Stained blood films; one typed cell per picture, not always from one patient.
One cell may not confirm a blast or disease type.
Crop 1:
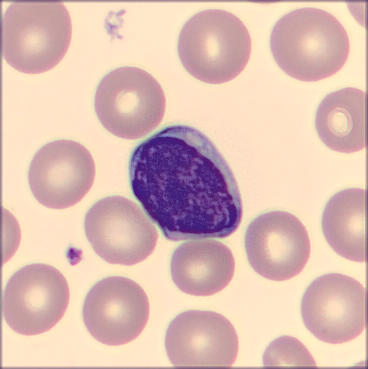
Chronic lymphocytic leukemia cell.
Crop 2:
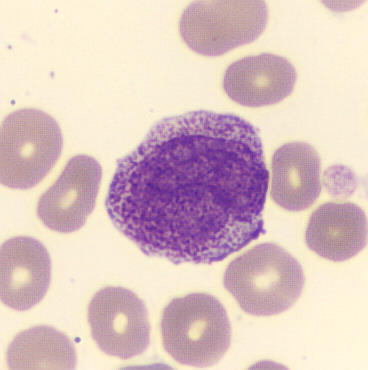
Acute promyelocytic leukemia (AML-M3) cell.
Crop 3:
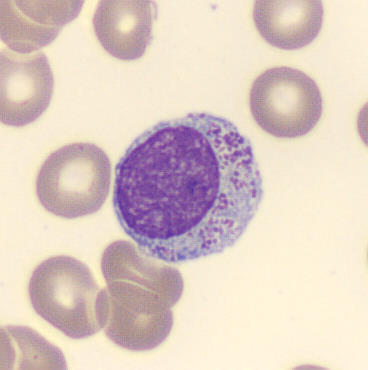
Large granular lymphocyte.